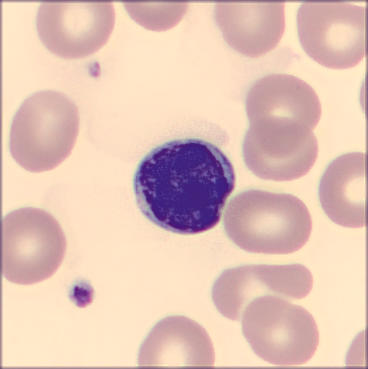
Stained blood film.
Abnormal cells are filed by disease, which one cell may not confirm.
Chronic lymphocytic leukemia cell.